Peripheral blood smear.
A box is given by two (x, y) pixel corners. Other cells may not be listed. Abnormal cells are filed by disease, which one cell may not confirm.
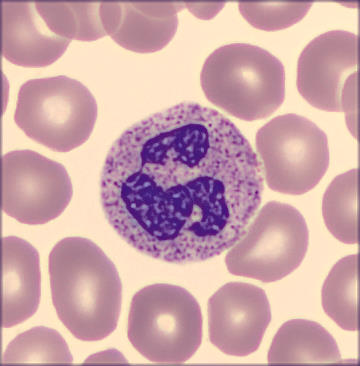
Neutrophil: (99, 99)-(263, 265)